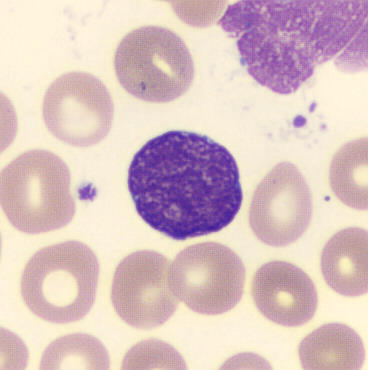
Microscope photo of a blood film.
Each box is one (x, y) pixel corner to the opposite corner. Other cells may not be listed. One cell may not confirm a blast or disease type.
Mantle cell lymphoma cell: (126, 127) to (245, 241)
Lysed cell: (224, 3) to (368, 92)